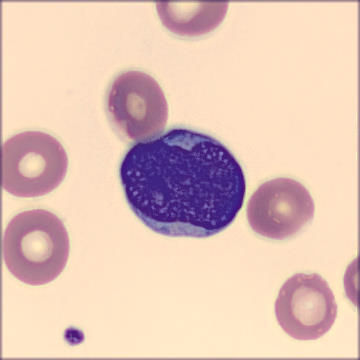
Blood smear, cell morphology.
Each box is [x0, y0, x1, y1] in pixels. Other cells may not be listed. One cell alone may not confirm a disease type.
Lymphoblast: [118, 123, 247, 241]